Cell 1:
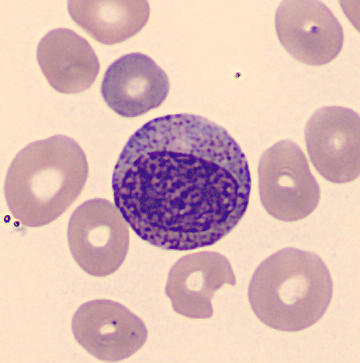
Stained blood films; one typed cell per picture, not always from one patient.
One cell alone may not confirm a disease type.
Myelocyte.
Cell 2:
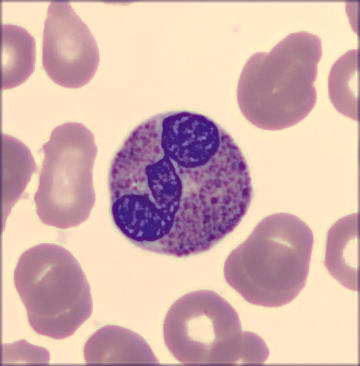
Eosinophil.
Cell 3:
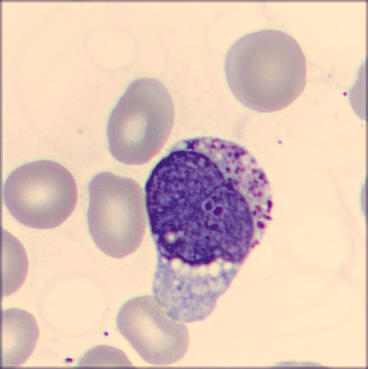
Basophil.